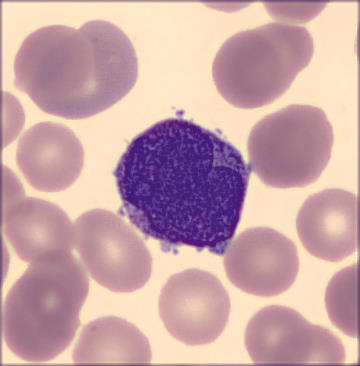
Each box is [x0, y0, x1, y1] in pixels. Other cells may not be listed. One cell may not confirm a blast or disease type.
Blood smear, cell morphology.
[112, 116, 250, 256]: acute promyelocytic leukemia (AML-M3) cell